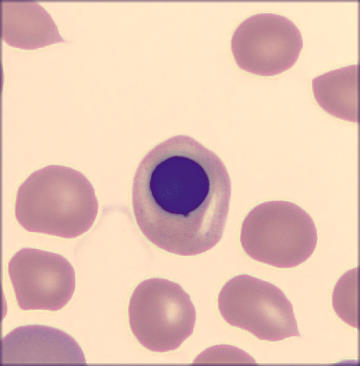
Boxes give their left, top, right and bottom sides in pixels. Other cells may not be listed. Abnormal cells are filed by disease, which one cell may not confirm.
Peripheral blood smear.
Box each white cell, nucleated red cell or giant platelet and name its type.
Erythroblast: left=131, top=135, right=231, bottom=256